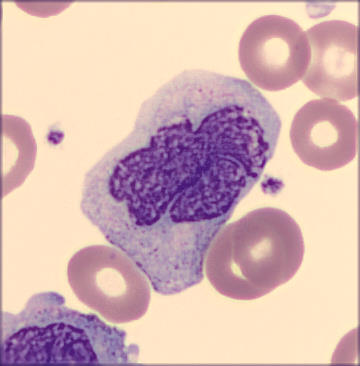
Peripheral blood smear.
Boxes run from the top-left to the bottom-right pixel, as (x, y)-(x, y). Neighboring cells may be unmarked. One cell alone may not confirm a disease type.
Monocyte: (83, 66)-(277, 295)